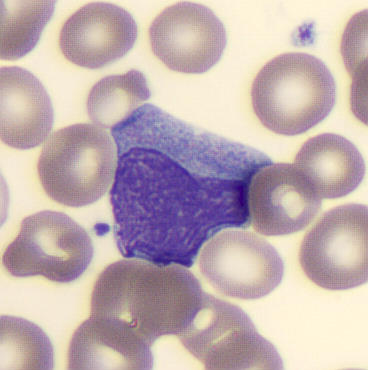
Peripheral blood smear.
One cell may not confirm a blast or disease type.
Myeloblast.